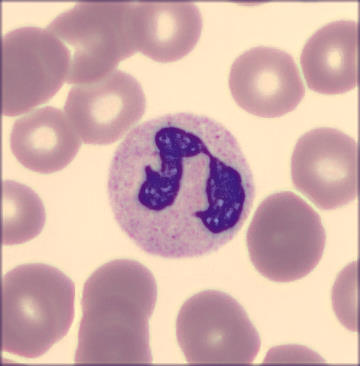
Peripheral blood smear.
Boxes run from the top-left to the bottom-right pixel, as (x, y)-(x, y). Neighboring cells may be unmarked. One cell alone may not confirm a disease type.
(105, 110)-(255, 260): neutrophil